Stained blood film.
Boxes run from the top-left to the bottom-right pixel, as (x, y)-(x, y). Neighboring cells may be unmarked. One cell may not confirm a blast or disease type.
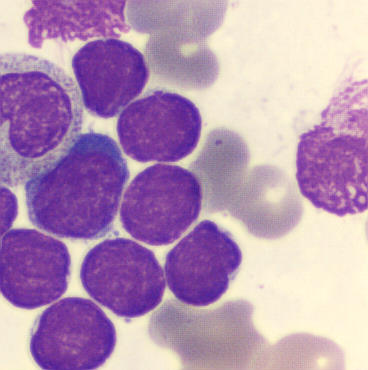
9 cells are marked: follicular lymphoma cell (8) and lysed cell (1).
(1, 217)-(66, 299): follicular lymphoma cell
(25, 123)-(107, 217): follicular lymphoma cell
(30, 301)-(110, 361): follicular lymphoma cell
(62, 228)-(156, 305): follicular lymphoma cell
(69, 39)-(130, 118): follicular lymphoma cell
(115, 88)-(203, 164): follicular lymphoma cell
(120, 164)-(197, 241): follicular lymphoma cell
(162, 223)-(247, 300): follicular lymphoma cell
(270, 77)-(368, 209): lysed cell